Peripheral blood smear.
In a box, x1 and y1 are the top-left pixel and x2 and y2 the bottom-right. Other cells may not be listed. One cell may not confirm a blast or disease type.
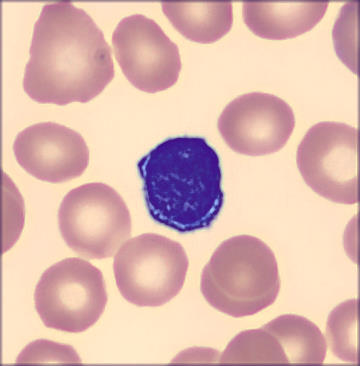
Lymphocyte: x1=136 y1=133 x2=224 y2=233